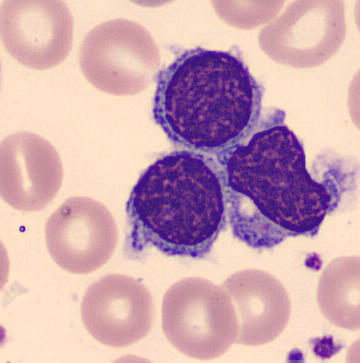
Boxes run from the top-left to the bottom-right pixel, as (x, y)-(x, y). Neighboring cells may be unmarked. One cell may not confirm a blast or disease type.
Peripheral blood smear.
(123, 150)-(227, 262): marginal zone lymphoma cell
(150, 43)-(262, 152): marginal zone lymphoma cell
(218, 105)-(329, 252): marginal zone lymphoma cell
3 cells are marked: marginal zone lymphoma cell (3).